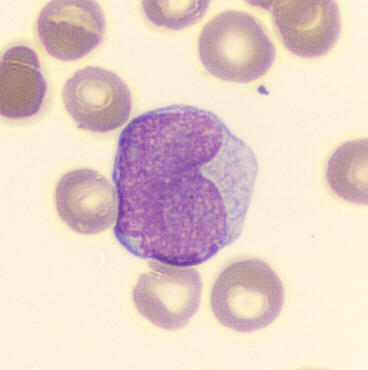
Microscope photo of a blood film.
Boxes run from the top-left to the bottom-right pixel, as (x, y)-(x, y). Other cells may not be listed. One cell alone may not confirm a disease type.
(106, 103)-(258, 269): acute promyelocytic leukemia (AML-M3) cell